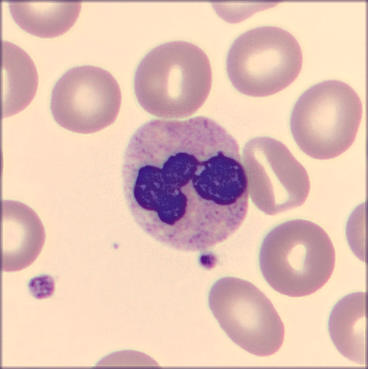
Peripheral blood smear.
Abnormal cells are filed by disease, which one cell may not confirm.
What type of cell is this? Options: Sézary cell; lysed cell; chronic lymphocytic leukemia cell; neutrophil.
Neutrophil.